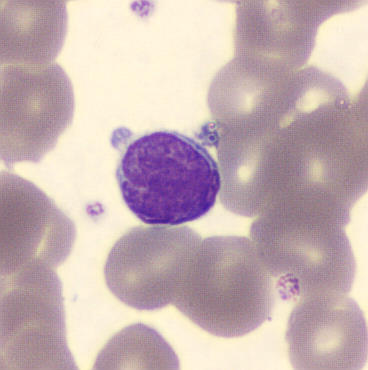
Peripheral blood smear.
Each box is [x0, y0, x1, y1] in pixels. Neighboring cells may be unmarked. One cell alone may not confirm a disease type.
Sézary cell: [116, 127, 220, 225]